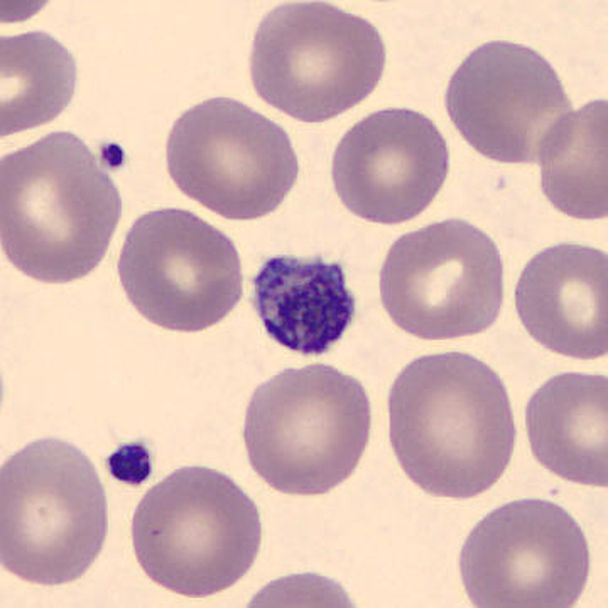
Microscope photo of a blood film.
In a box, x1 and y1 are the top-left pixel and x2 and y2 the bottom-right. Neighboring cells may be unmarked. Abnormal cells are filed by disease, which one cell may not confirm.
x1=250 y1=254 x2=356 y2=355: giant platelet